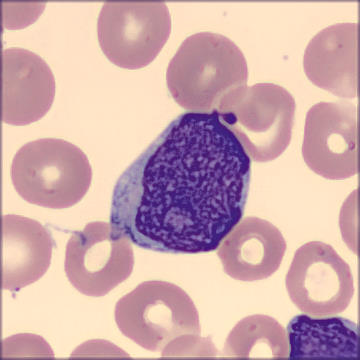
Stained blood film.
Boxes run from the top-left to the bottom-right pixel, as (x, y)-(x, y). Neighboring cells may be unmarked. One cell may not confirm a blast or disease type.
Undifferentiated blast: (110, 111)-(253, 256)